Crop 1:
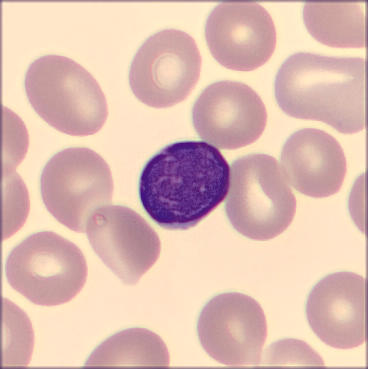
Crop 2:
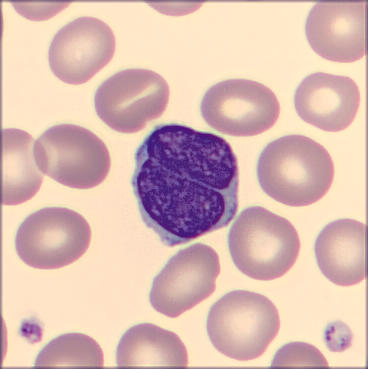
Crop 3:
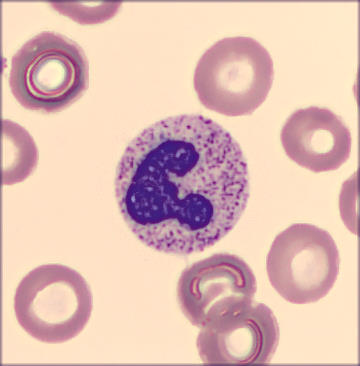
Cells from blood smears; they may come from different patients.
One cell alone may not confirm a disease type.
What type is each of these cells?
Crop 1: lymphoblast
Crop 2: Sézary cell
Crop 3: neutrophil